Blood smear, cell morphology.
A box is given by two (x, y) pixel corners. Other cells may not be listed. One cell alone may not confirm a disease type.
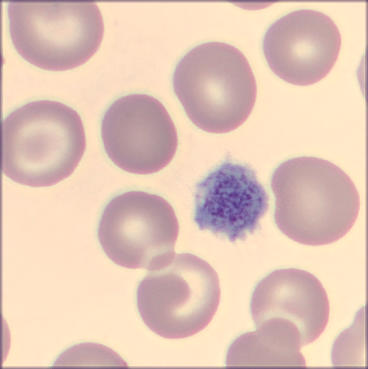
Giant platelet: (190, 158)-(267, 240)